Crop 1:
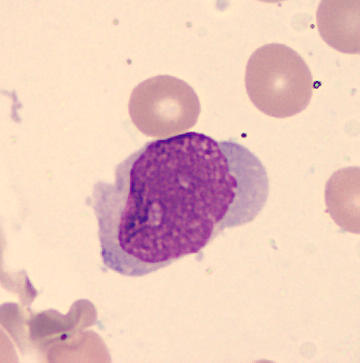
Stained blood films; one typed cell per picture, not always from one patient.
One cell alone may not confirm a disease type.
Undifferentiated blast.
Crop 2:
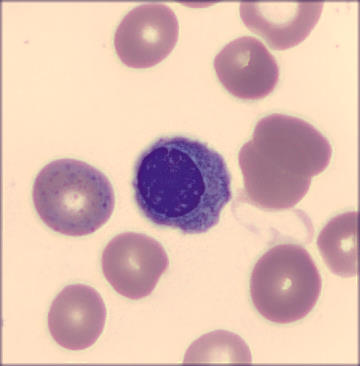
Erythroblast.
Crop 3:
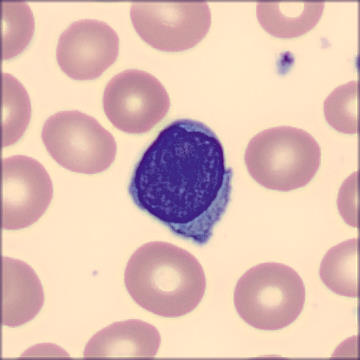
Sézary cell.